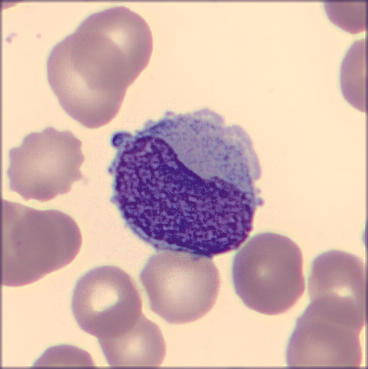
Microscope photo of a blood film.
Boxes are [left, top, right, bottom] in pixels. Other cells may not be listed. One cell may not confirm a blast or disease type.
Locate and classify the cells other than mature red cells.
Monocyte: [106, 105, 261, 259]